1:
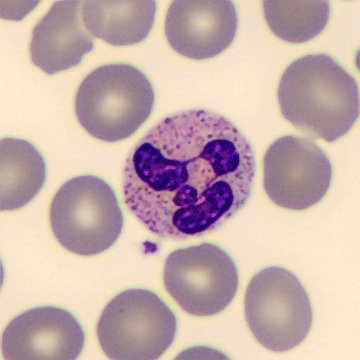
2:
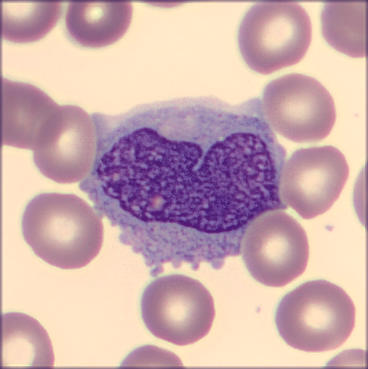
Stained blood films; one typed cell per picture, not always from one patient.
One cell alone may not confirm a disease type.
1: neutrophil
2: monocyte